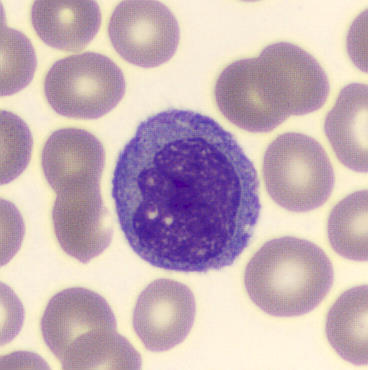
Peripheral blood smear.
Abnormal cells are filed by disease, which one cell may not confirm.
Monocyte.